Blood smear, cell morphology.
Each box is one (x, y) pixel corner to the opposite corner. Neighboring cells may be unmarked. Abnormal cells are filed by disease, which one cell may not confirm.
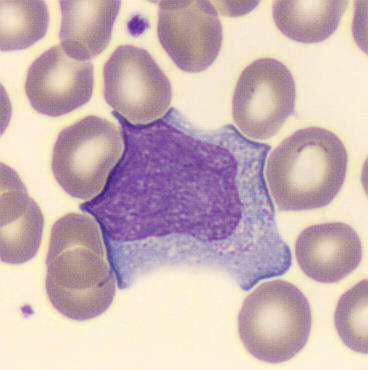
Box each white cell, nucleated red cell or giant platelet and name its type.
Hyperbasophilic/activated lymphocyte: (81, 103) to (289, 295)